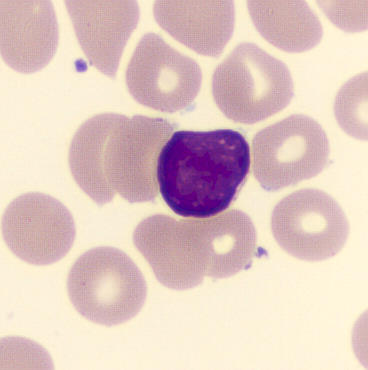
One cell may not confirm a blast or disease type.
Peripheral blood smear.
The cell is a follicular lymphoma cell.